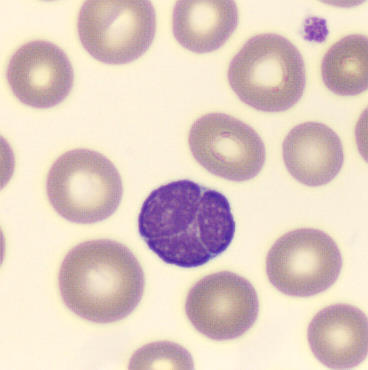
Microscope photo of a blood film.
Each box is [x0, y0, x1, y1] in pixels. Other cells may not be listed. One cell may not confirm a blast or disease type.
Follicular lymphoma cell: [136, 175, 237, 270]